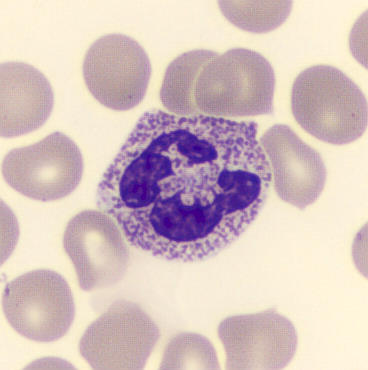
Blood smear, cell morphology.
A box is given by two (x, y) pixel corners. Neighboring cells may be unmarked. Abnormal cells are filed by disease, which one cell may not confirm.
Neutrophil: (96, 102)-(272, 264)